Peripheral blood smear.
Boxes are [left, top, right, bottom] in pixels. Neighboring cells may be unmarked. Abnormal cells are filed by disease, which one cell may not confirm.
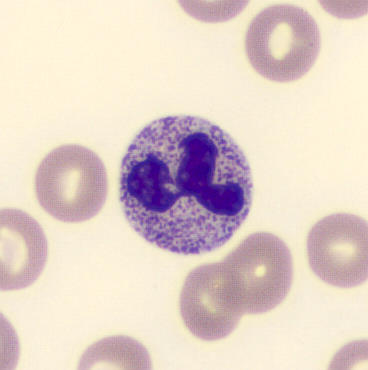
Neutrophil: [115, 110, 256, 258]